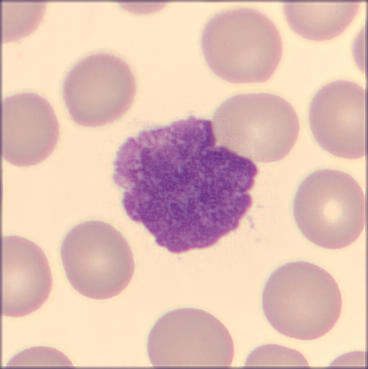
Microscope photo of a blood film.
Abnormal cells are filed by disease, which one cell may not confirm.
Classified as a lysed cell.